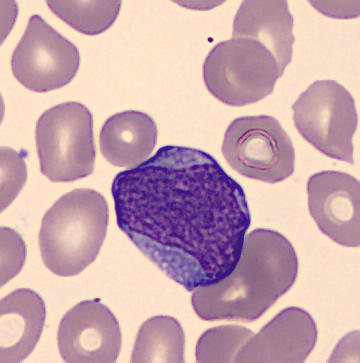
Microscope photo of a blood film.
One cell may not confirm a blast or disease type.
Classified as a myeloblast.